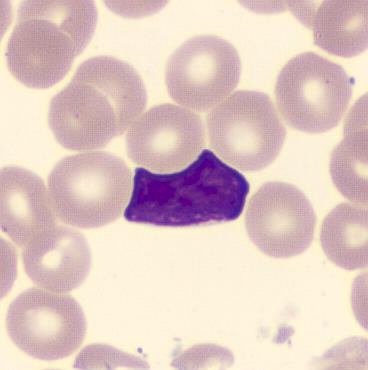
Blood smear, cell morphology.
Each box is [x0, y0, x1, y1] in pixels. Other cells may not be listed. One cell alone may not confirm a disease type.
[123, 148, 251, 231]: follicular lymphoma cell